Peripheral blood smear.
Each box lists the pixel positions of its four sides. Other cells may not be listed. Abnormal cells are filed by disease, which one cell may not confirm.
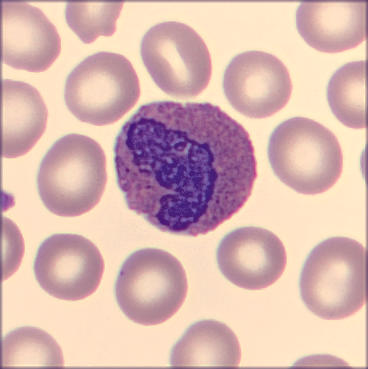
left=110, top=99, right=258, bottom=239: eosinophil